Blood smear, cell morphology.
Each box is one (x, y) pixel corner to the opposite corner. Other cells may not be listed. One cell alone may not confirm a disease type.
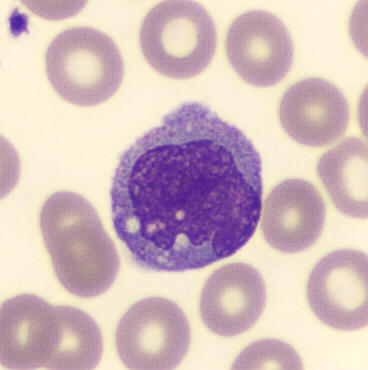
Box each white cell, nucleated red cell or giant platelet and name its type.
Monocyte: (107, 101) to (266, 275)